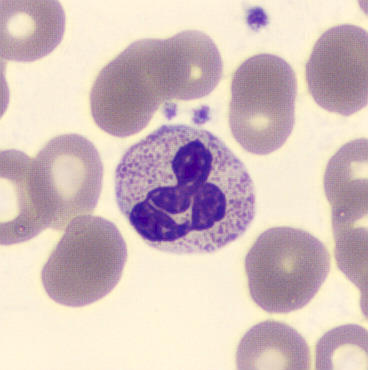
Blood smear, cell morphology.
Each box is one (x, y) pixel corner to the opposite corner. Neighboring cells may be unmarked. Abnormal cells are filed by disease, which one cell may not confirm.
Neutrophil: (112, 122) to (257, 259)